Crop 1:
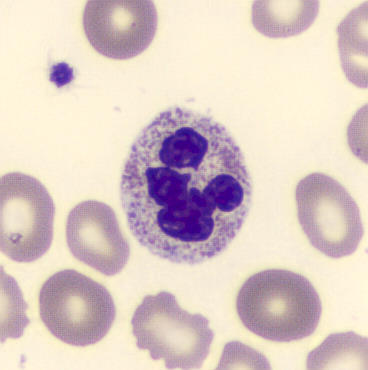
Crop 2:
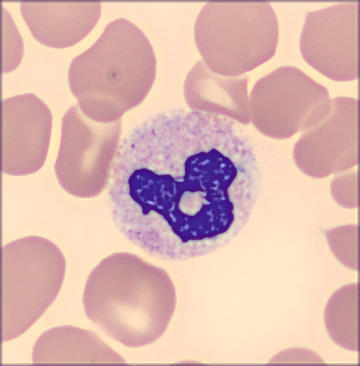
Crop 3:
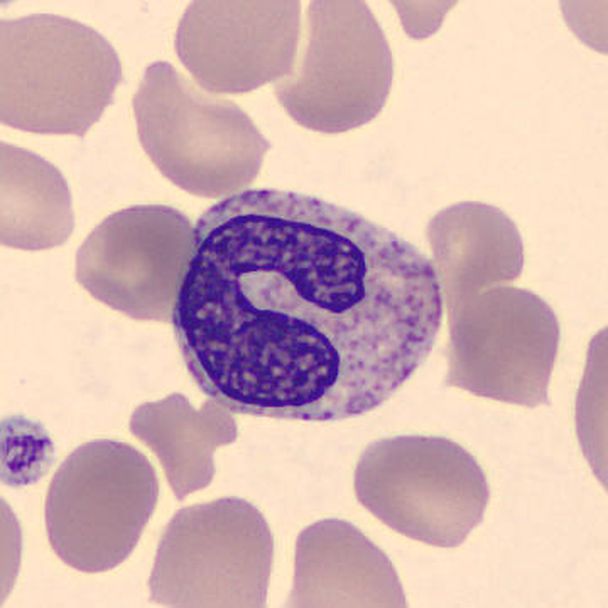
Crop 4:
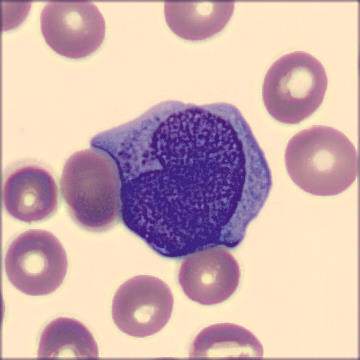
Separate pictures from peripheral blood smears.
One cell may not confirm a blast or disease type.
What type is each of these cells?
Crop 1: neutrophil
Crop 2: neutrophil
Crop 3: metamyelocyte
Crop 4: acute promyelocytic leukemia (AML-M3) cell